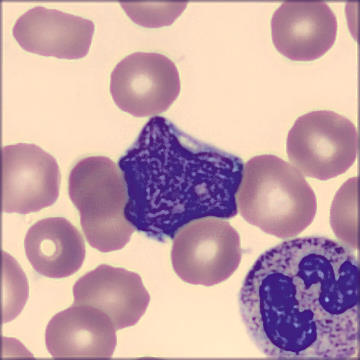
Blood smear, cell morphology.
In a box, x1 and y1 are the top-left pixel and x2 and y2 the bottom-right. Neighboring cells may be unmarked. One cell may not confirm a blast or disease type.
Lymphoblast: x1=118 y1=114 x2=245 y2=243